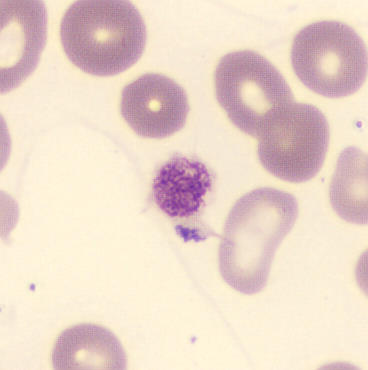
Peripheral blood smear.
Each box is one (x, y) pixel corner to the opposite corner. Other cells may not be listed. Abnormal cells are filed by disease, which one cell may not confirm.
(140, 147) to (230, 214): giant platelet